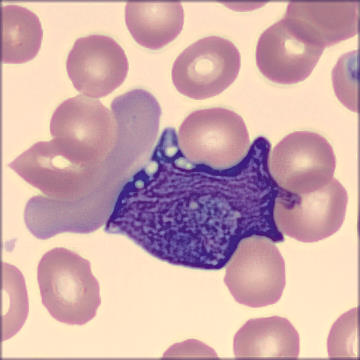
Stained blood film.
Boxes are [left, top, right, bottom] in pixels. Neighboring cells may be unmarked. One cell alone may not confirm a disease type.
[102, 129, 282, 271]: lymphoblast